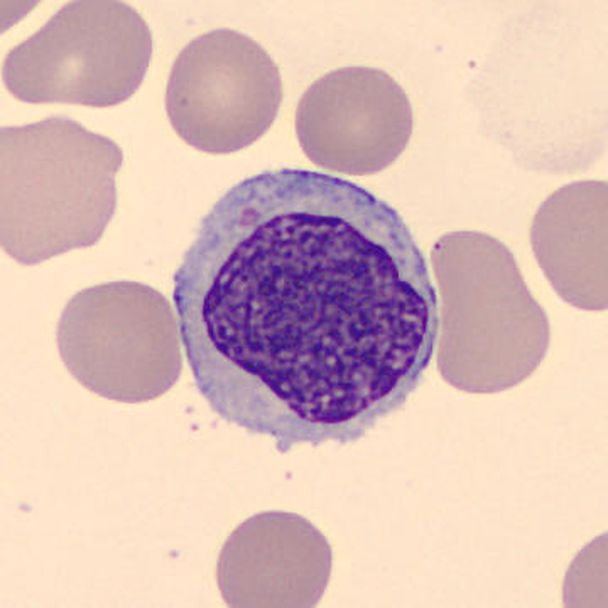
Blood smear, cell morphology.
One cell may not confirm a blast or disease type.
Marginal zone lymphoma cell.